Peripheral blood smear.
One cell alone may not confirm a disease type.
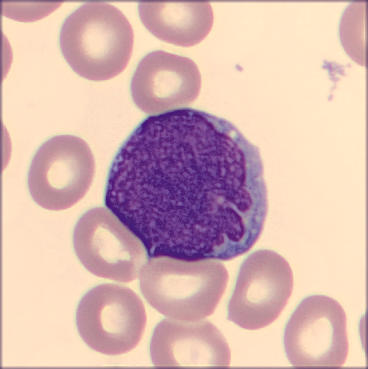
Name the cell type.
Lymphoblast.